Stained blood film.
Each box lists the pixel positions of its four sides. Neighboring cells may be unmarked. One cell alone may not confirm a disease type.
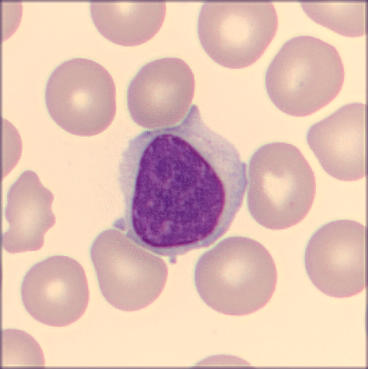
Lymphocyte: left=118, top=107, right=246, bottom=260